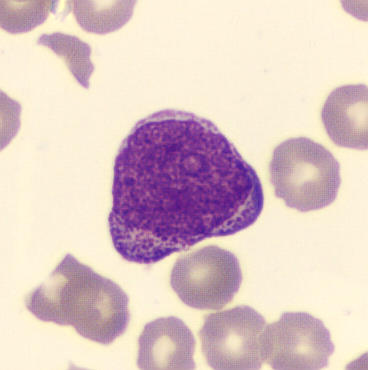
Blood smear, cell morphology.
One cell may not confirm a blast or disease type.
Classified as an acute promyelocytic leukemia (AML-M3) cell.